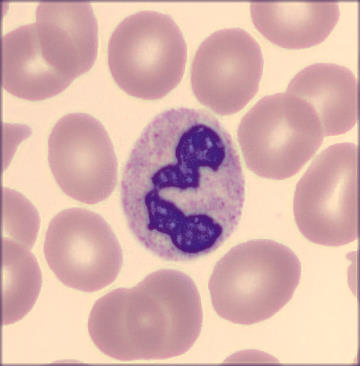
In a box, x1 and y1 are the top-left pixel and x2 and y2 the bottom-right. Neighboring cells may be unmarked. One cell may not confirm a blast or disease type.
Peripheral blood smear.
Neutrophil: x1=119 y1=106 x2=247 y2=261